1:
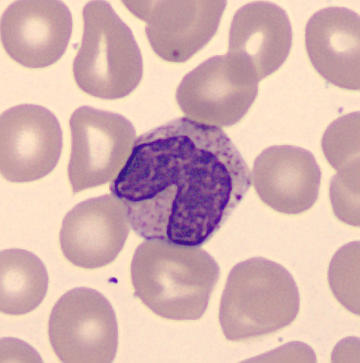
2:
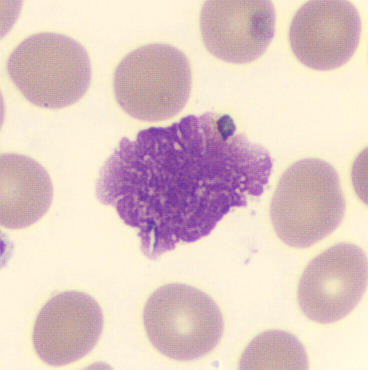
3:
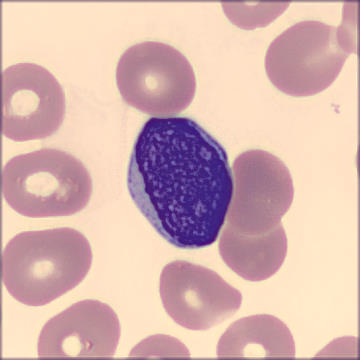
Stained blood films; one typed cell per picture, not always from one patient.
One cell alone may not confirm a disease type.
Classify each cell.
1: metamyelocyte
2: lysed cell
3: undifferentiated blast